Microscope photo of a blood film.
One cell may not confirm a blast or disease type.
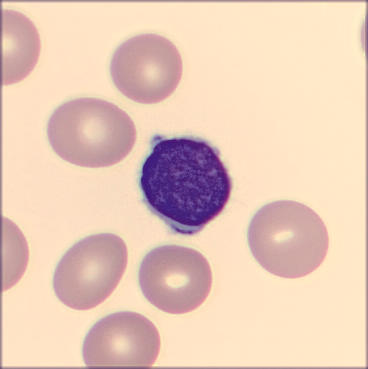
Classified as a lymphocyte.